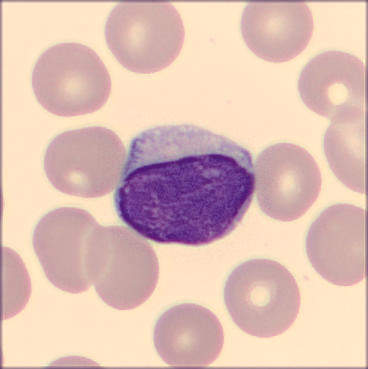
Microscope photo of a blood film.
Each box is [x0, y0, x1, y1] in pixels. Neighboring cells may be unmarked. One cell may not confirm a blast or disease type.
[114, 121, 257, 248]: chronic lymphocytic leukemia cell